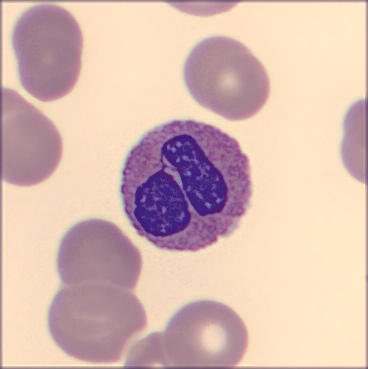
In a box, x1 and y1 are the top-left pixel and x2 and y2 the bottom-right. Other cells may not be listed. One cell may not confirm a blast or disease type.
Blood smear, cell morphology.
x1=118 y1=117 x2=254 y2=255: eosinophil